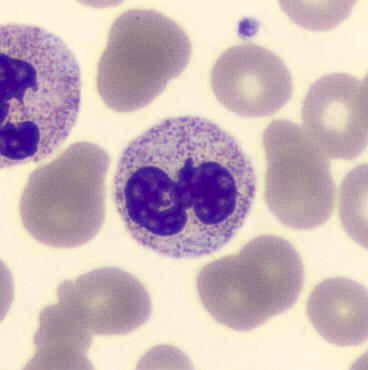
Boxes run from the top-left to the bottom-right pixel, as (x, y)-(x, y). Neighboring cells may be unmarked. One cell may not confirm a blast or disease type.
Microscope photo of a blood film.
Neutrophil: (0, 10)-(82, 162)
Neutrophil: (112, 115)-(258, 262)